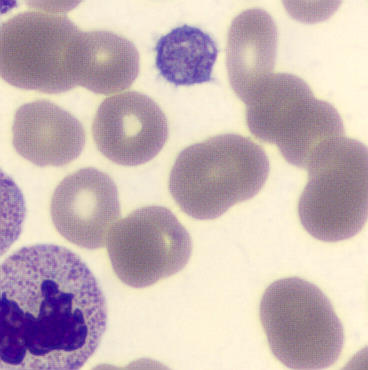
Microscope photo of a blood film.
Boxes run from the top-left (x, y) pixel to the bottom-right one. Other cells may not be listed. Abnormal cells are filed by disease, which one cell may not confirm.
(153, 23) to (220, 87): giant platelet